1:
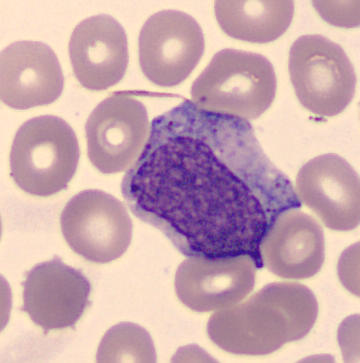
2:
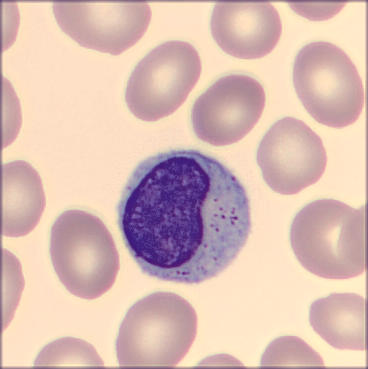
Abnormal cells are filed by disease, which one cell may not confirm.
Cells from blood smears; they may come from different patients.
1: large granular lymphocyte
2: large granular lymphocyte